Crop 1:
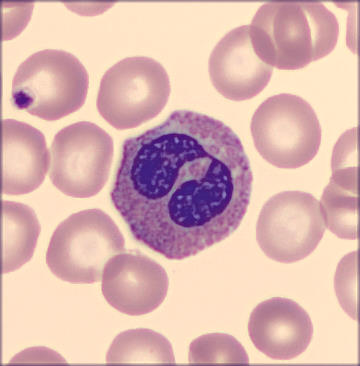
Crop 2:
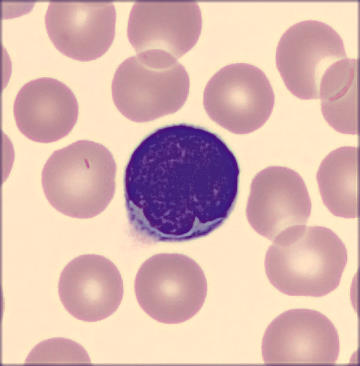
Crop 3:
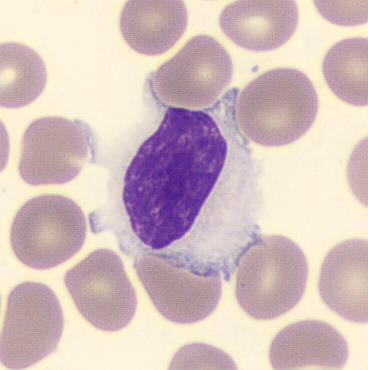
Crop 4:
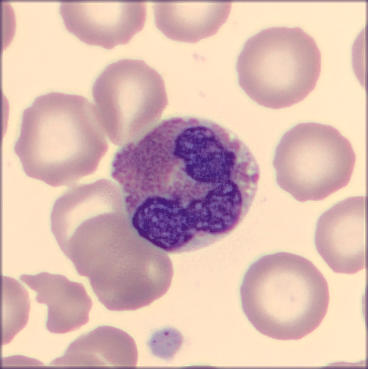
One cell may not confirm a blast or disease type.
Separate pictures from peripheral blood smears.
Crop 1: eosinophil
Crop 2: Sézary cell
Crop 3: hyperbasophilic/activated lymphocyte
Crop 4: eosinophil